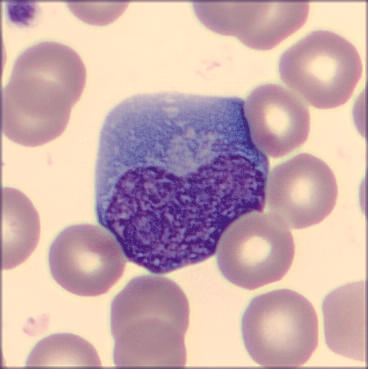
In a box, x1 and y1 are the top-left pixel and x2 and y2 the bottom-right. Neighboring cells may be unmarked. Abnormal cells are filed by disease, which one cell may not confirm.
Blood smear, cell morphology.
x1=92 y1=89 x2=267 y2=275: hyperbasophilic/activated lymphocyte